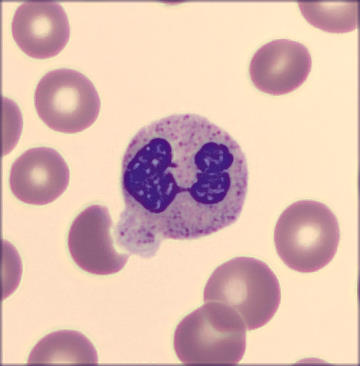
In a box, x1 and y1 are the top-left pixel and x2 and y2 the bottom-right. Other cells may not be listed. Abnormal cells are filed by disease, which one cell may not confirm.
Microscope photo of a blood film.
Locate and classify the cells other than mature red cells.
Neutrophil: x1=118 y1=113 x2=250 y2=243